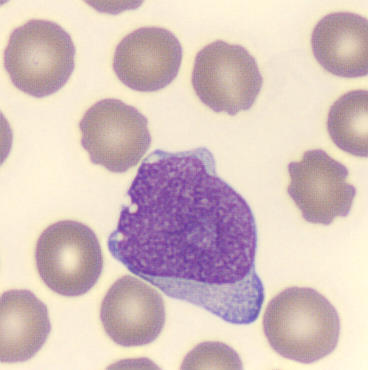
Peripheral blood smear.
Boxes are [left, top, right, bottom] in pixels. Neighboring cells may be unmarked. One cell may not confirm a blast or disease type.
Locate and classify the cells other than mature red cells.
Undifferentiated blast: [105, 143, 265, 325]